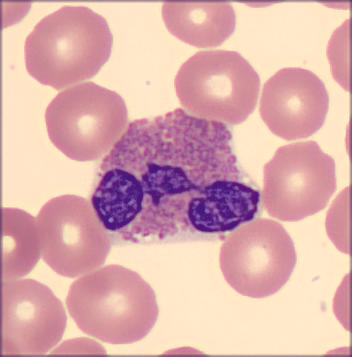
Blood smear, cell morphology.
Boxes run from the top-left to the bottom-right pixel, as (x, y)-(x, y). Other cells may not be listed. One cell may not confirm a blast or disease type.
(91, 105)-(259, 248): eosinophil